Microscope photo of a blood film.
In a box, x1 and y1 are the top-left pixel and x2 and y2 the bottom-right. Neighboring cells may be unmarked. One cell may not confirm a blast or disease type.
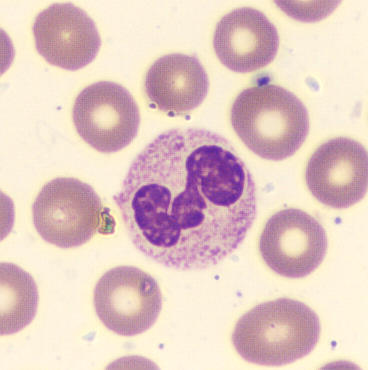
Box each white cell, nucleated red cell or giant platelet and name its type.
Neutrophil: x1=115 y1=123 x2=259 y2=273